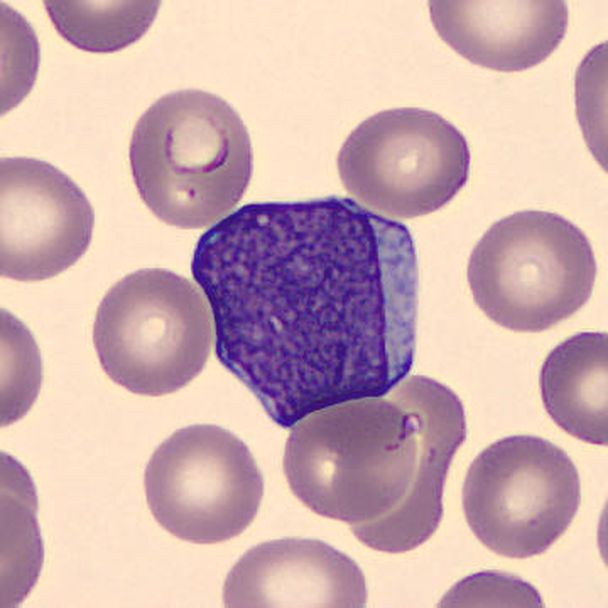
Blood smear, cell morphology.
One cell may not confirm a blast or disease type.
Classified as a myeloblast.